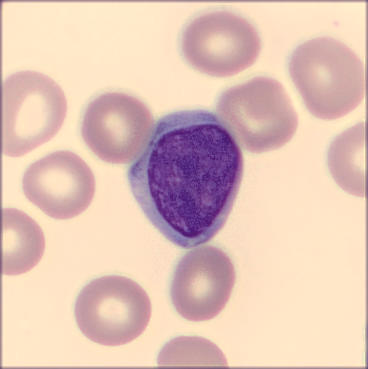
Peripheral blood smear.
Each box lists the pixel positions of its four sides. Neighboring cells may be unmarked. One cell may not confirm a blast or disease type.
left=128, top=105, right=243, bottom=247: lymphocyte